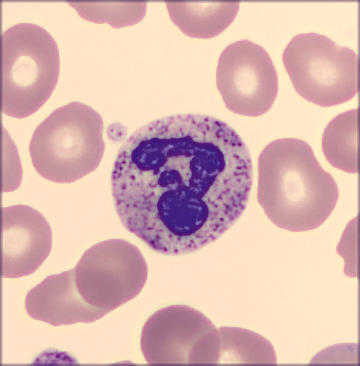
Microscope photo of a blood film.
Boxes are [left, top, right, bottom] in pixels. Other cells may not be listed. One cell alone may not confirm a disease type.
[109, 111, 253, 259]: neutrophil